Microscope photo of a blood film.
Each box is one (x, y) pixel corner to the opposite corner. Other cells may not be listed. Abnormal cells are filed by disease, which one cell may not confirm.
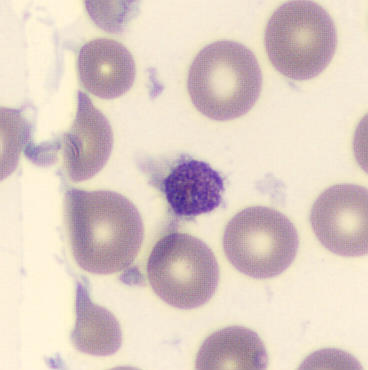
Giant platelet: (160, 154) to (227, 220)